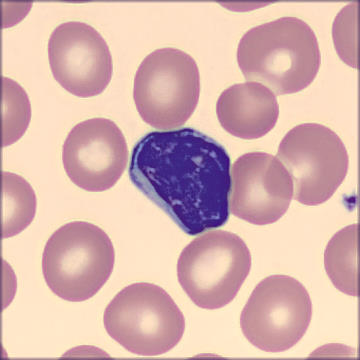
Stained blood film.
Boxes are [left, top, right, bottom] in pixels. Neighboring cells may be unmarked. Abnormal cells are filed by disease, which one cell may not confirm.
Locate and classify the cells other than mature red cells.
Chronic lymphocytic leukemia cell: [130, 124, 230, 235]